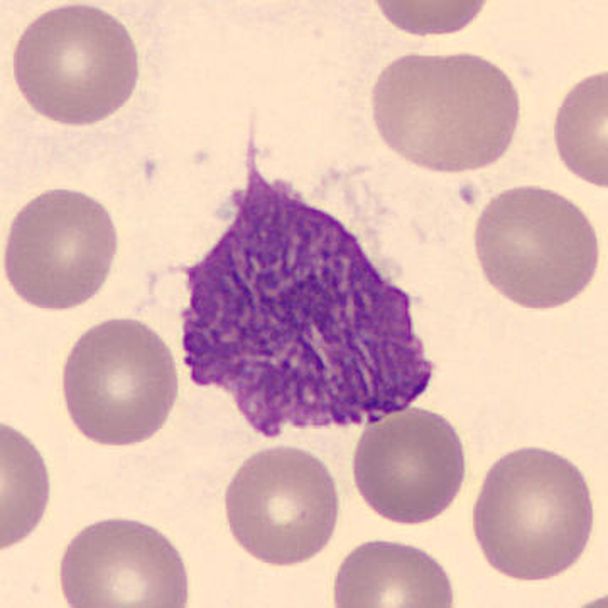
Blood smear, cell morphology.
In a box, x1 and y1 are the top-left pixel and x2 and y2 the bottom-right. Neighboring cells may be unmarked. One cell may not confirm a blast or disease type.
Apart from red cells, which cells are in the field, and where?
Lysed cell: x1=181 y1=176 x2=433 y2=434